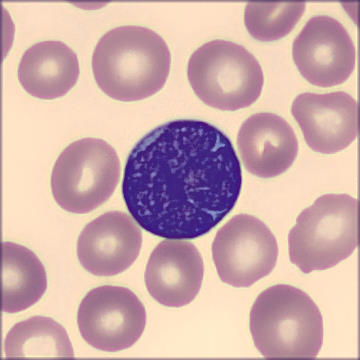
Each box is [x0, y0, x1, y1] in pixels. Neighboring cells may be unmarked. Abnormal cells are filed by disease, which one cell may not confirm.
Peripheral blood smear.
Undifferentiated blast: [121, 116, 244, 241]